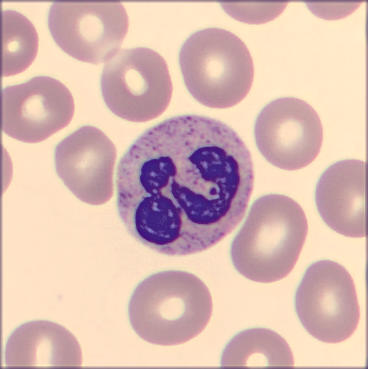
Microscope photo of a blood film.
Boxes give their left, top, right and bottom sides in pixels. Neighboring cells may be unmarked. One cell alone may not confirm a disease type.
Neutrophil: left=114, top=114, right=255, bottom=260